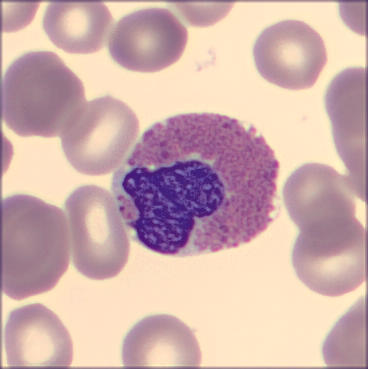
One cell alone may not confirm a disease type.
Microscope photo of a blood film.
Eosinophil.